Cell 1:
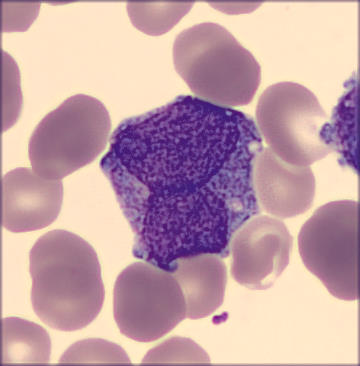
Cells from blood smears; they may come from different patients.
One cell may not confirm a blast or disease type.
Acute promyelocytic leukemia (AML-M3) cell.
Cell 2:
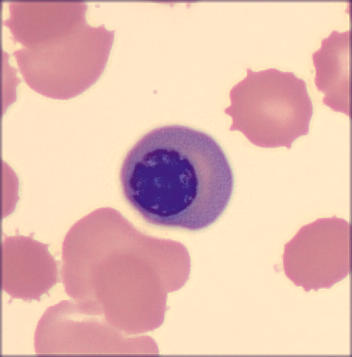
Erythroblast.
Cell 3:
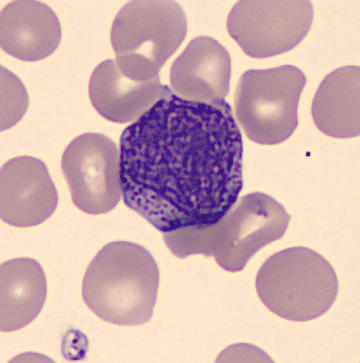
Myelocyte.